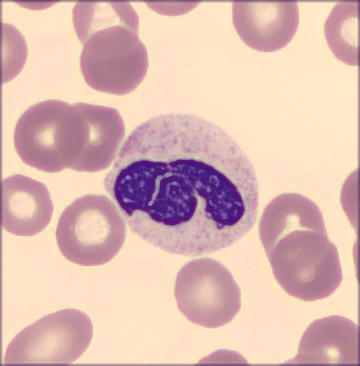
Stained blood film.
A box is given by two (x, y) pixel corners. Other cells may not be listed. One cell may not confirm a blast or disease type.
(106, 113)-(260, 259): neutrophil